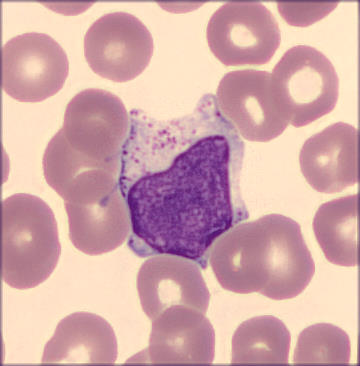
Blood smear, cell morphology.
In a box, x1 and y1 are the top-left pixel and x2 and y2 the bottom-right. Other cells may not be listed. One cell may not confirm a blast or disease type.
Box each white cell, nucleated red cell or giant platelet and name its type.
Large granular lymphocyte: x1=118 y1=96 x2=248 y2=265